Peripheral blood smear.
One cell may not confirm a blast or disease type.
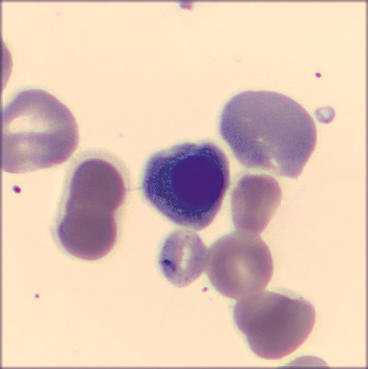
The cell is an erythroblast.